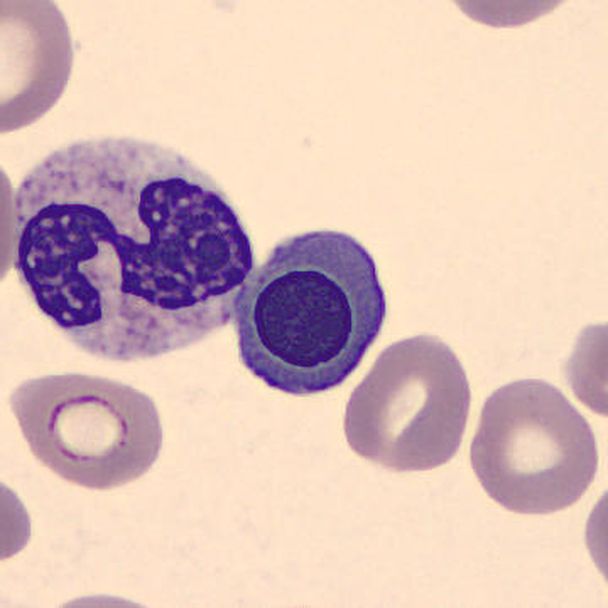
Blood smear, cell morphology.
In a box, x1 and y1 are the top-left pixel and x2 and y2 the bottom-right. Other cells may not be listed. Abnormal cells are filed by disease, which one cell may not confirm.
x1=11 y1=133 x2=253 y2=367: neutrophil
x1=238 y1=228 x2=386 y2=397: erythroblast